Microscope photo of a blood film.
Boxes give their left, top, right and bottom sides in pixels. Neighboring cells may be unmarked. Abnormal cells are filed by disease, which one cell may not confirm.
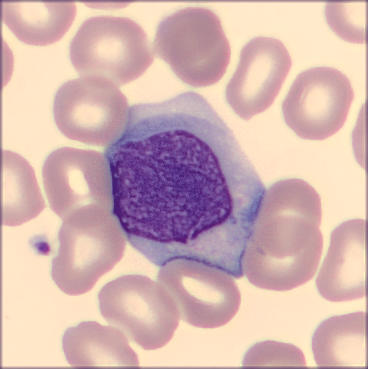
Hyperbasophilic/activated lymphocyte: left=103, top=93, right=265, bottom=280